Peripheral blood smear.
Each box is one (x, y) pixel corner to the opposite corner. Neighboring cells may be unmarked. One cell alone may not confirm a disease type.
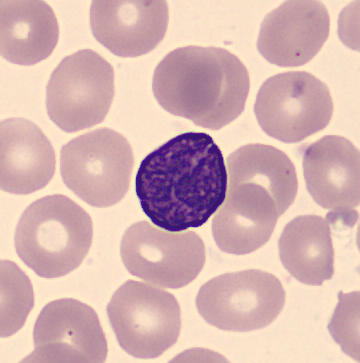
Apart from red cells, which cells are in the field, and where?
Follicular lymphoma cell: (133, 131) to (227, 232)